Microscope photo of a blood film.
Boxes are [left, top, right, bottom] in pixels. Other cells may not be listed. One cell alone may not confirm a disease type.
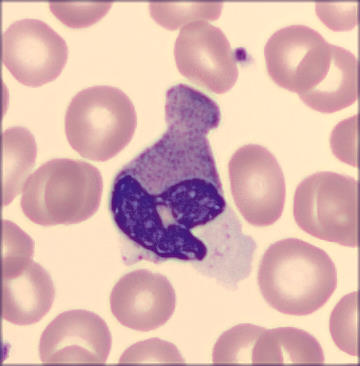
[106, 125, 247, 288]: neutrophil